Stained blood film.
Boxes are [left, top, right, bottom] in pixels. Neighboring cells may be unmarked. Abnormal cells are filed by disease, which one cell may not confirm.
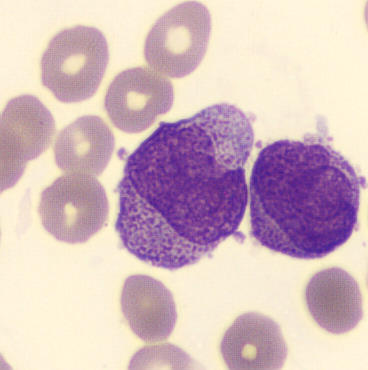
Acute promyelocytic leukemia (AML-M3) cell: [111, 104, 256, 271]
Acute promyelocytic leukemia (AML-M3) cell: [247, 129, 362, 261]